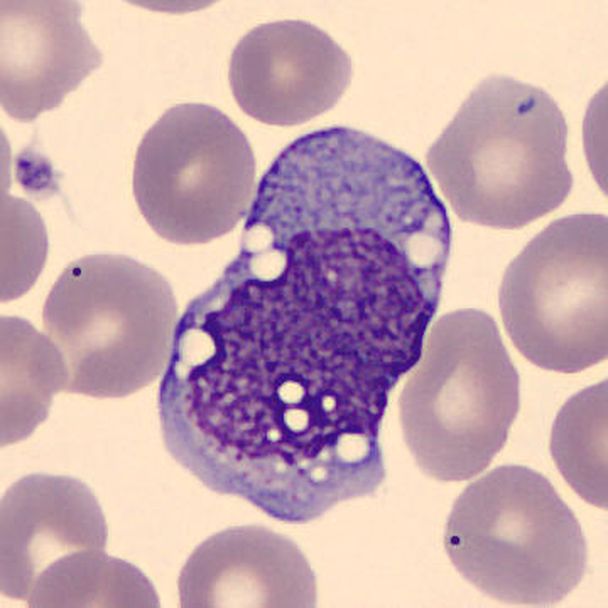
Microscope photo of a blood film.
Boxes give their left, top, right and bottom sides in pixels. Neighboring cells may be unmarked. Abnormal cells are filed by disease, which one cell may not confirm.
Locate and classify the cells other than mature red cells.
Monocyte: left=160, top=124, right=452, bottom=522